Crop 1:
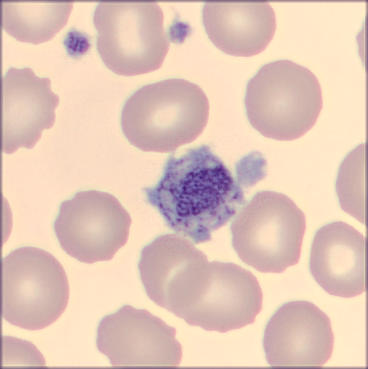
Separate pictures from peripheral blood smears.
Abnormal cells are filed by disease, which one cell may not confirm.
Giant platelet.
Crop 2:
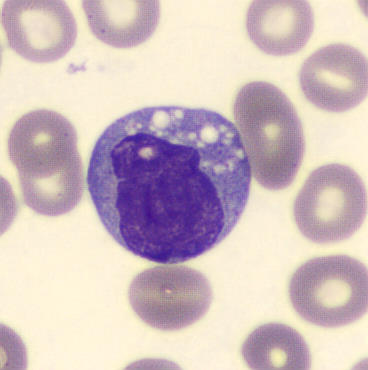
Monocyte.
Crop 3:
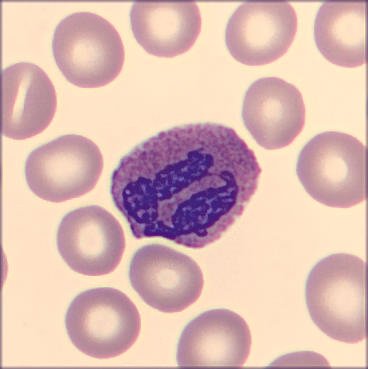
Eosinophil.
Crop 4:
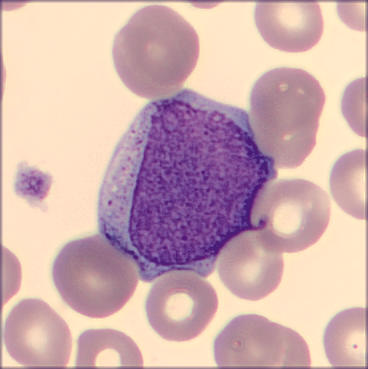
Myeloblast.